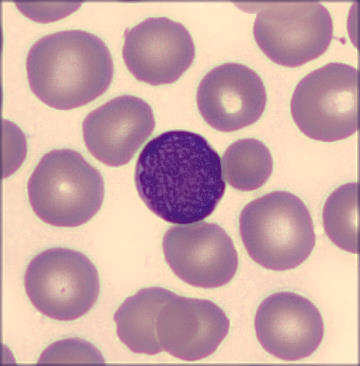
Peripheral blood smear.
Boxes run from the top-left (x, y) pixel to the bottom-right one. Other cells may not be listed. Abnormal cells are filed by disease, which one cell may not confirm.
(133, 127) to (224, 223): follicular lymphoma cell